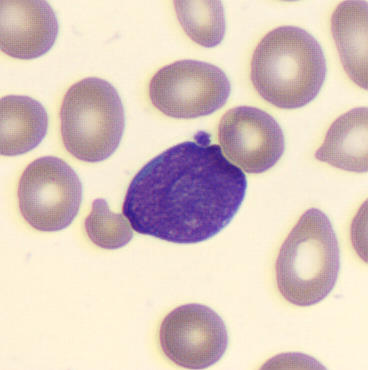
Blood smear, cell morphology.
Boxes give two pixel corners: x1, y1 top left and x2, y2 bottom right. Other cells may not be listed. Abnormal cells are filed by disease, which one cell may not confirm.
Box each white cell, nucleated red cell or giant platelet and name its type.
Lymphoblast: x1=122 y1=129 x2=249 y2=247